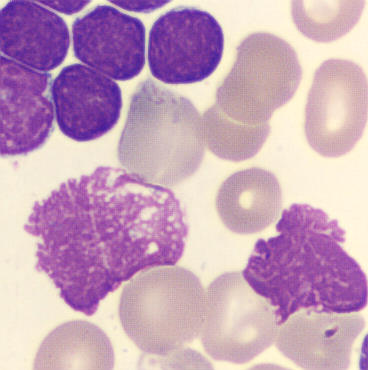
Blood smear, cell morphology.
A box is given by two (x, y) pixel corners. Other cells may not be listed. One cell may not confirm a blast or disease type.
(32, 168)-(182, 301): lysed cell
(41, 56)-(123, 133): follicular lymphoma cell
(71, 4)-(146, 81): follicular lymphoma cell
(146, 8)-(233, 83): follicular lymphoma cell
(240, 187)-(361, 325): lysed cell
5 cells are marked: follicular lymphoma cell (3) and lysed cell (2).